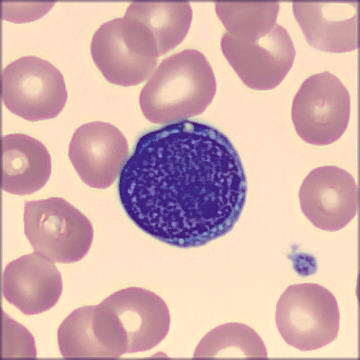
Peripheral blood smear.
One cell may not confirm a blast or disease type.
Lymphoblast.